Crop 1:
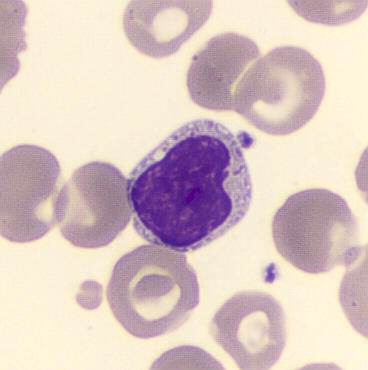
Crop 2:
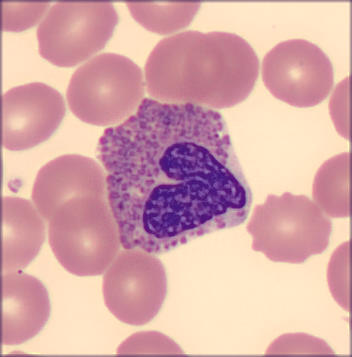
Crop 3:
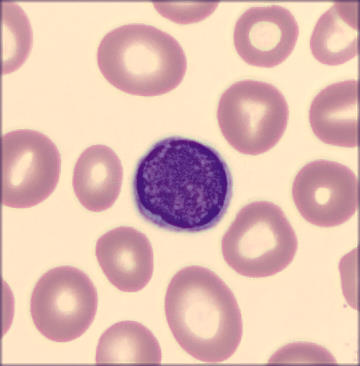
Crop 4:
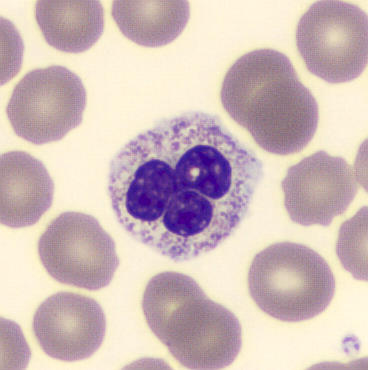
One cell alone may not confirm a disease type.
Stained blood films; one typed cell per picture, not always from one patient.
Crop 1: large granular lymphocyte
Crop 2: eosinophil
Crop 3: chronic lymphocytic leukemia cell
Crop 4: neutrophil